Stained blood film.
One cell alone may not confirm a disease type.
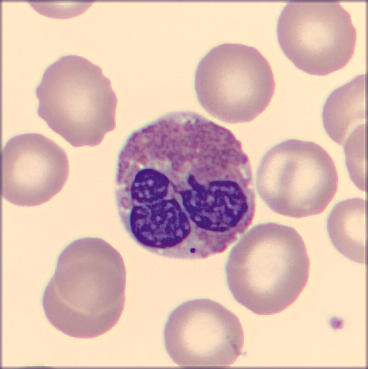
Eosinophil.